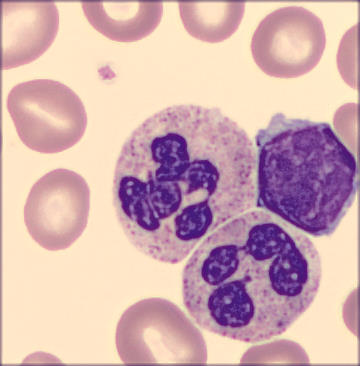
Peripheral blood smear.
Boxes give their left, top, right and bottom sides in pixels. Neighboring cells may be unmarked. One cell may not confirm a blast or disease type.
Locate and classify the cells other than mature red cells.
3 cells are marked: neutrophil (2) and chronic lymphocytic leukemia cell (1).
Neutrophil: left=100, top=102, right=247, bottom=251
Neutrophil: left=183, top=204, right=327, bottom=332
Chronic lymphocytic leukemia cell: left=254, top=111, right=355, bottom=239